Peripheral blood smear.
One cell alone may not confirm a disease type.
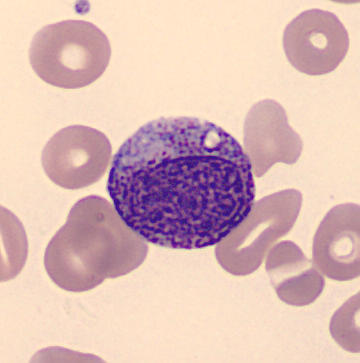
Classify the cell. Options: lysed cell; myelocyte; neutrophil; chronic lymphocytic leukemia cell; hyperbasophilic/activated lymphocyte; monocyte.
The cell is a myelocyte.